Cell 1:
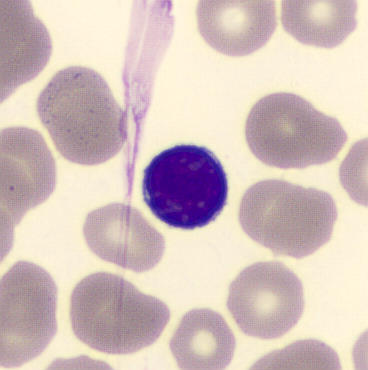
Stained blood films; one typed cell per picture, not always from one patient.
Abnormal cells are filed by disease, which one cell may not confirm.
Chronic lymphocytic leukemia cell.
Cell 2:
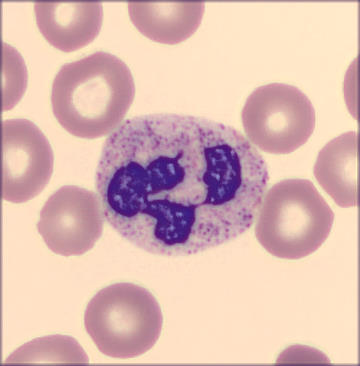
Neutrophil.
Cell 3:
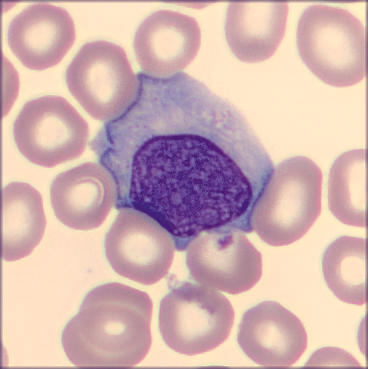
Hyperbasophilic/activated lymphocyte.
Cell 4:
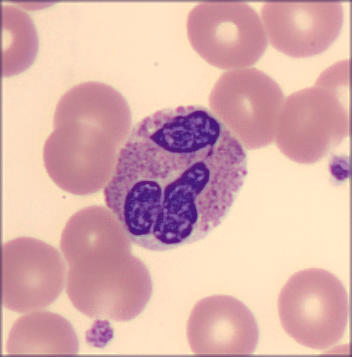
Eosinophil.